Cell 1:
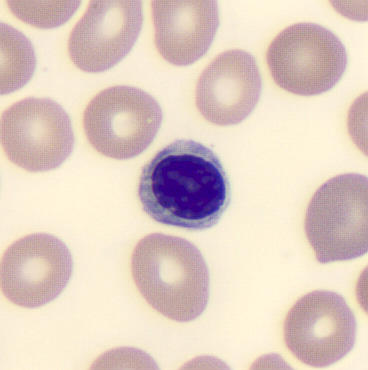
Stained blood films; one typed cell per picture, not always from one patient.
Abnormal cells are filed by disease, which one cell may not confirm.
Erythroblast.
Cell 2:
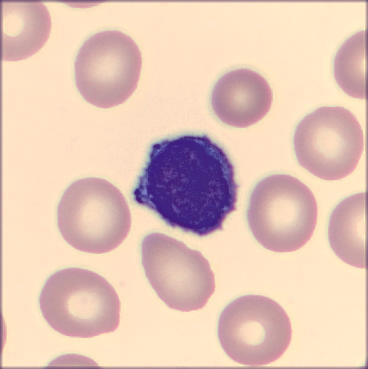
Lymphocyte.
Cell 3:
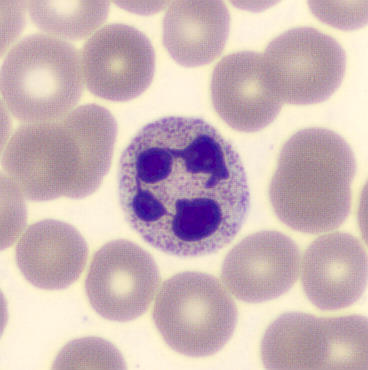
Neutrophil.
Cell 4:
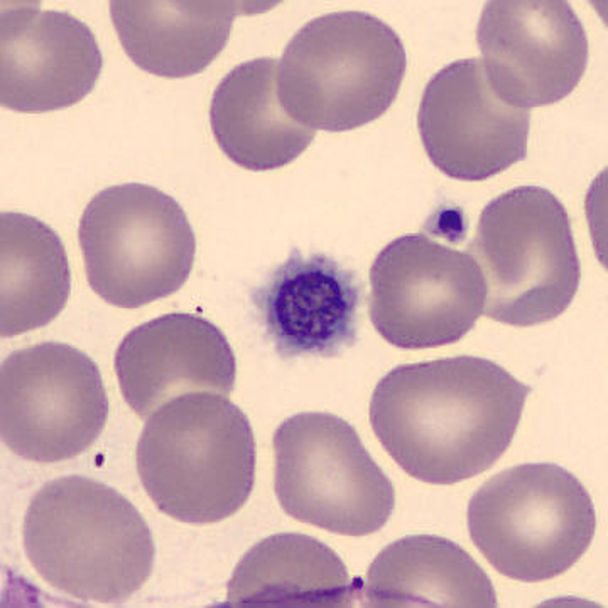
Giant platelet.